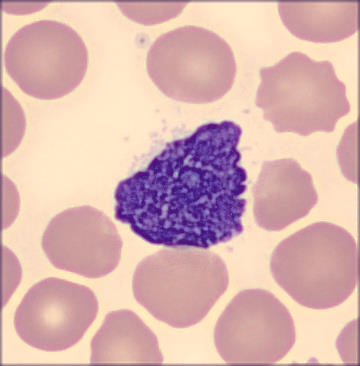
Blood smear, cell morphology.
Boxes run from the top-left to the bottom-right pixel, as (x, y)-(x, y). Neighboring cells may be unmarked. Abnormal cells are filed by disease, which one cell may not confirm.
(111, 119)-(250, 253): lysed cell